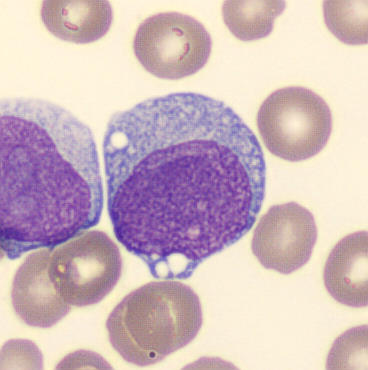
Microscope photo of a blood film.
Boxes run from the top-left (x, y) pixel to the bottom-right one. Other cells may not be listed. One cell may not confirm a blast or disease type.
(0, 79) to (93, 267): monoblast
(101, 88) to (268, 283): monoblast